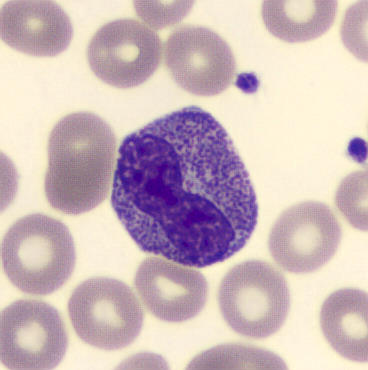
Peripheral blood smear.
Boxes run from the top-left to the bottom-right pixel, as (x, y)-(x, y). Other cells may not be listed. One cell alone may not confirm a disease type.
Metamyelocyte: (108, 105)-(261, 270)